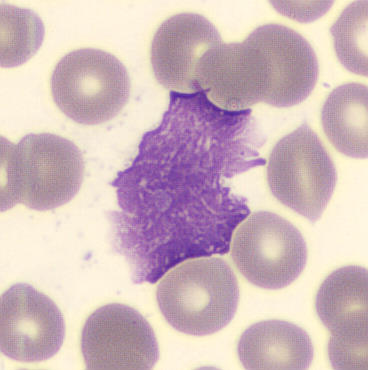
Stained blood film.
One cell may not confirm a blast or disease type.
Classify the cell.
The cell is a lysed cell.